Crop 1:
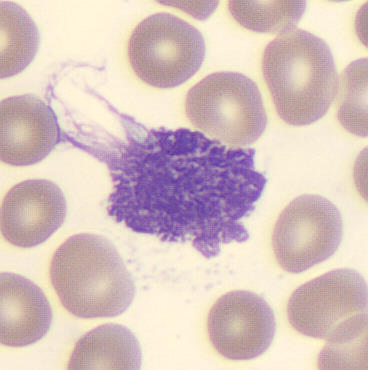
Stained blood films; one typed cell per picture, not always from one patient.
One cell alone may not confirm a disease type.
Lysed cell.
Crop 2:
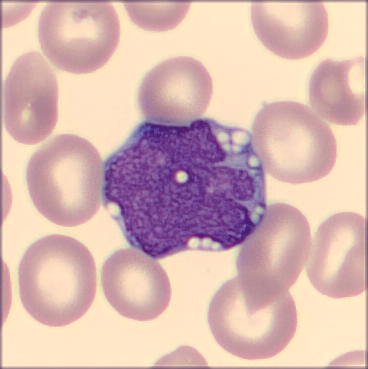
Lymphoblast.